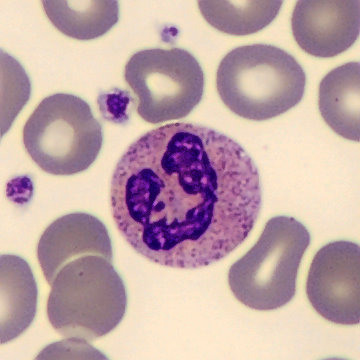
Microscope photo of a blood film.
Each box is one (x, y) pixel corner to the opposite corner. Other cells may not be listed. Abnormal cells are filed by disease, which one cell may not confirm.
(108, 120) to (263, 271): neutrophil